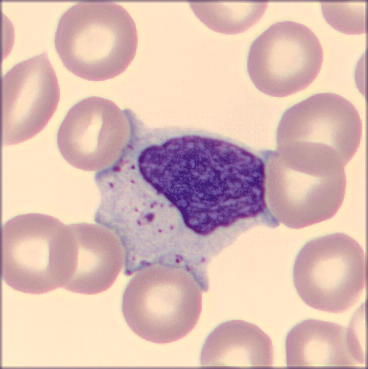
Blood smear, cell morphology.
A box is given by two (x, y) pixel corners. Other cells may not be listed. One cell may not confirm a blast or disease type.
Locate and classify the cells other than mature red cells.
Large granular lymphocyte: (94, 123)-(266, 286)